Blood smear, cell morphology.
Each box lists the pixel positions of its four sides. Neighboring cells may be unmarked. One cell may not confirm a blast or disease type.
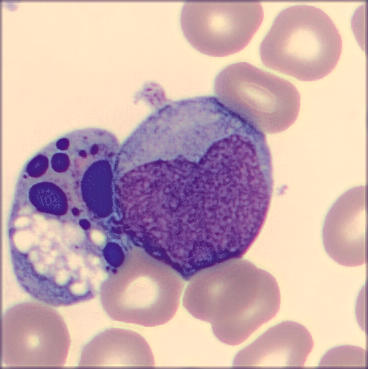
Lysed cell: left=9, top=113, right=108, bottom=313
Monoblast: left=112, top=94, right=274, bottom=283